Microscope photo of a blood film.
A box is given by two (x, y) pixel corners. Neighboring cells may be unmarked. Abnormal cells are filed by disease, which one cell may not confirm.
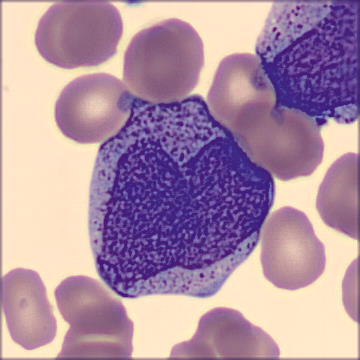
(85, 91)-(271, 299): acute promyelocytic leukemia (AML-M3) cell
(246, 5)-(350, 102): acute promyelocytic leukemia (AML-M3) cell